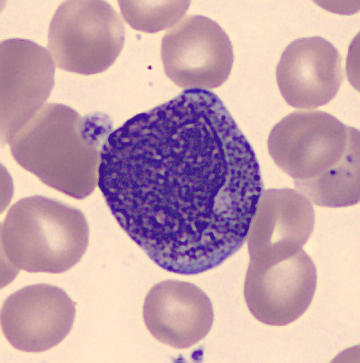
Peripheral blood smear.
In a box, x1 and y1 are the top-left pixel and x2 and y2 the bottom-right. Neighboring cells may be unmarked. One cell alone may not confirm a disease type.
x1=95 y1=87 x2=260 y2=278: promyelocyte